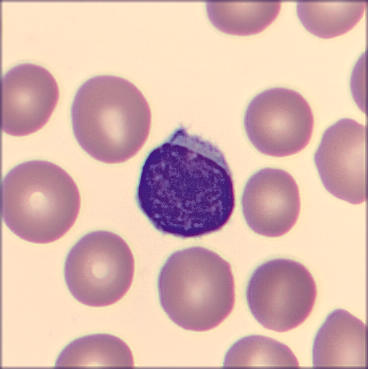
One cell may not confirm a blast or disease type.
Microscope photo of a blood film.
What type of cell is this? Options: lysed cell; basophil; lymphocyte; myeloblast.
Lymphocyte.